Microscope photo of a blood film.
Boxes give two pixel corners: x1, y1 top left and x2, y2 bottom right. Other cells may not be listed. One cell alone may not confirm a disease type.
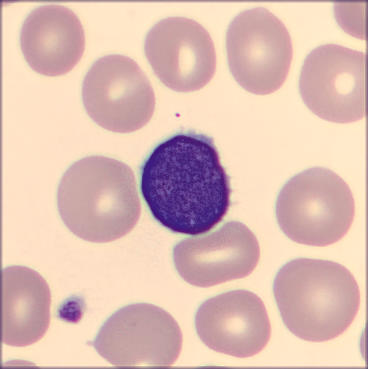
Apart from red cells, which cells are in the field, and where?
Follicular lymphoma cell: x1=138 y1=129 x2=231 y2=235